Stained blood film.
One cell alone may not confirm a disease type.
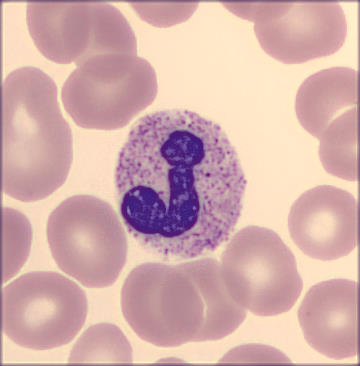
Neutrophil.